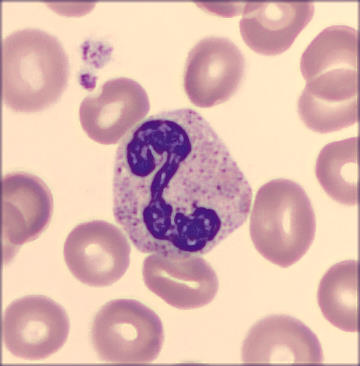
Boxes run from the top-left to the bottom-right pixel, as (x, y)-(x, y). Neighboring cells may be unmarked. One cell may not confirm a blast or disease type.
Microscope photo of a blood film.
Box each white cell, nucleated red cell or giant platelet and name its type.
Neutrophil: (111, 107)-(252, 260)